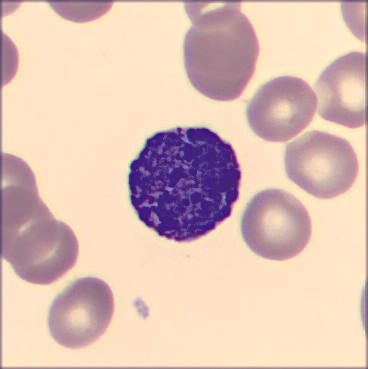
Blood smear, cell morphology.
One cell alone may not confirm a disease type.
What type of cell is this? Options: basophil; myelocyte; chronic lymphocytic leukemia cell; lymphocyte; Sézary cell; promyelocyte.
The cell is a basophil.